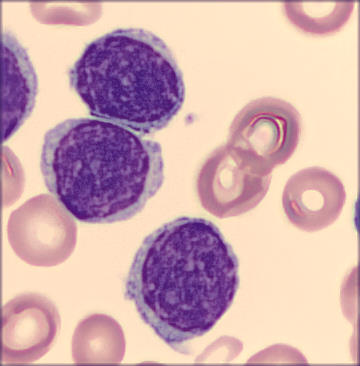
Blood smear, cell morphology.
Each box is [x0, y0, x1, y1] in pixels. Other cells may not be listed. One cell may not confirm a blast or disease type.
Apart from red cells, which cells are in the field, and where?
3 cells are marked: chronic lymphocytic leukemia cell (3).
Chronic lymphocytic leukemia cell: [39, 116, 164, 225]
Chronic lymphocytic leukemia cell: [69, 25, 185, 135]
Chronic lymphocytic leukemia cell: [124, 214, 240, 350]